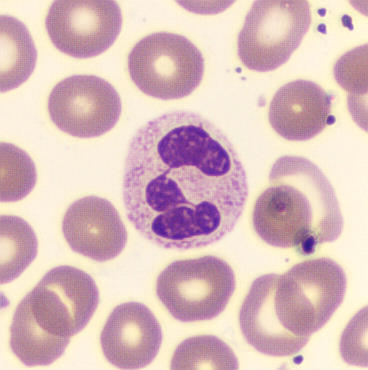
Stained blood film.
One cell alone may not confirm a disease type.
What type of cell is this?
Neutrophil.